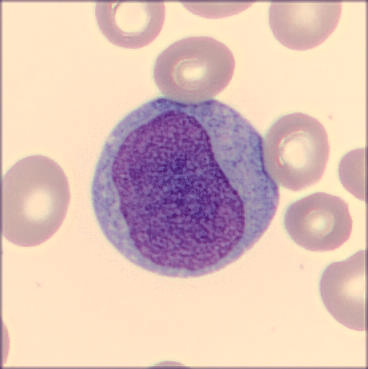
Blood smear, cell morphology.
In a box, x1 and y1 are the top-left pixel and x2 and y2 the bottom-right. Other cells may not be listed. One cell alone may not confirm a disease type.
Monoblast: x1=87 y1=93 x2=280 y2=279